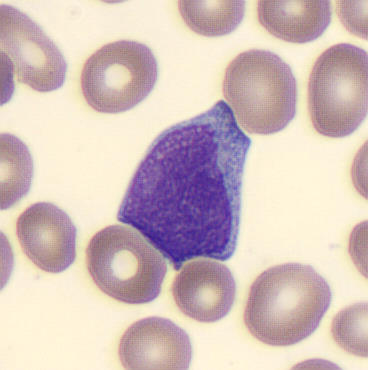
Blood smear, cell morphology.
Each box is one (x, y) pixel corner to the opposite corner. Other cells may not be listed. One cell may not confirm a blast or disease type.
Myeloblast: (115, 101) to (256, 270)